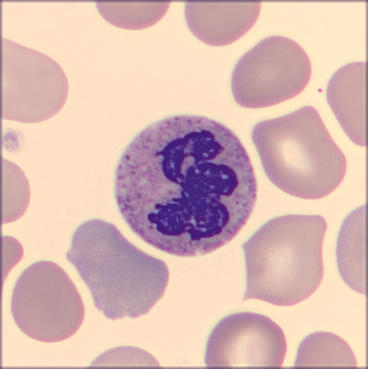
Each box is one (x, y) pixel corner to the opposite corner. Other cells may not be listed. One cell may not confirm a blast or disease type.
Blood smear, cell morphology.
Neutrophil: (112, 113) to (258, 261)